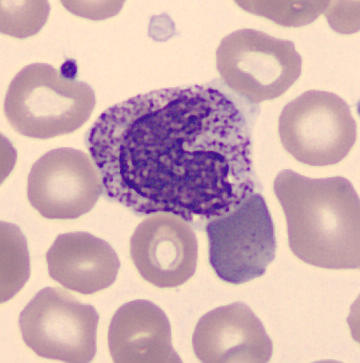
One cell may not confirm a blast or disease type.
Stained blood film.
Metamyelocyte.